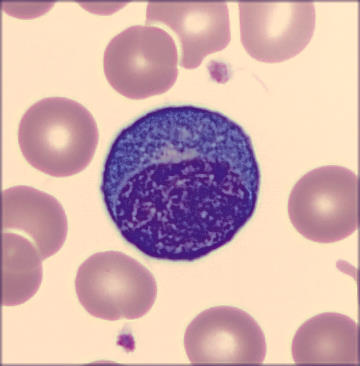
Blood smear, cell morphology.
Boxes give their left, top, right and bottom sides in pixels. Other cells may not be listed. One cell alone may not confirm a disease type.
Hyperbasophilic/activated lymphocyte: left=98, top=103, right=263, bottom=264